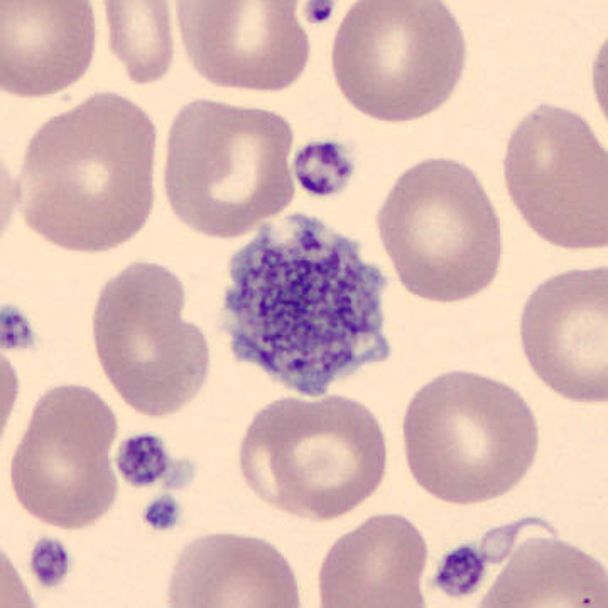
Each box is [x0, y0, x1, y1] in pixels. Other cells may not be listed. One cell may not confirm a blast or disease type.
Microscope photo of a blood film.
Giant platelet: [223, 211, 388, 396]